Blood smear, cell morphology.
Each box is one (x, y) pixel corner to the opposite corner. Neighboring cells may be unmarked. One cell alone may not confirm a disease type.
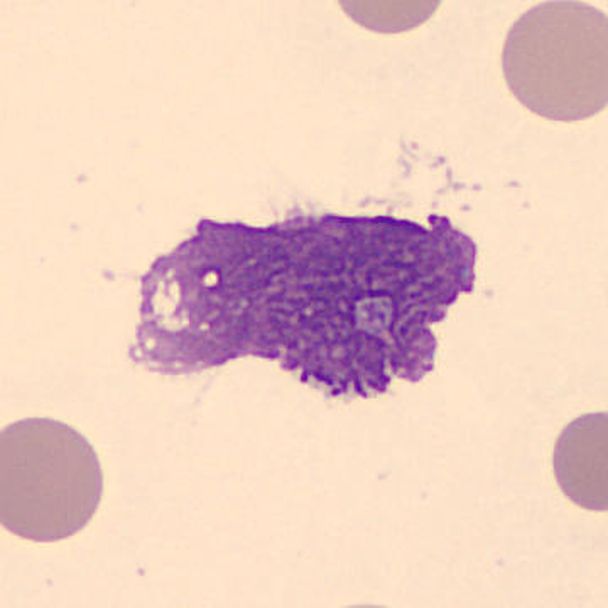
Lysed cell: (133, 202) to (470, 400)